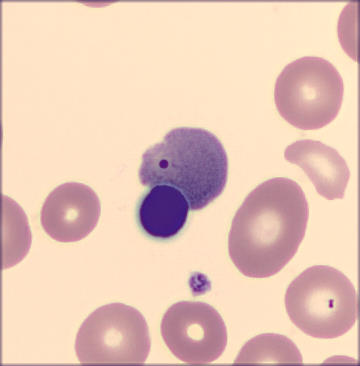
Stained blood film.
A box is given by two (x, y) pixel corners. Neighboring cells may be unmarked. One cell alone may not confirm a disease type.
Lysed cell: (133, 189)-(189, 241)
Erythroblast: (134, 123)-(229, 240)